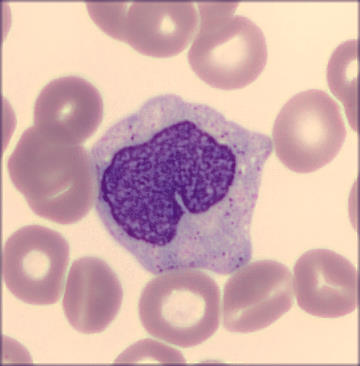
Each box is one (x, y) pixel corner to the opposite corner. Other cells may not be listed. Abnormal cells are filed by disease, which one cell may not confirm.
Stained blood film.
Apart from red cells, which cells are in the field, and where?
Monocyte: (87, 93) to (270, 276)